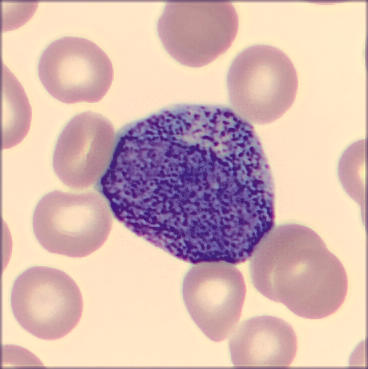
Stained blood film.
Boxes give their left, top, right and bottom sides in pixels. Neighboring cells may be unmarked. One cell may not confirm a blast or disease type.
Promyelocyte: left=99, top=100, right=276, bottom=266